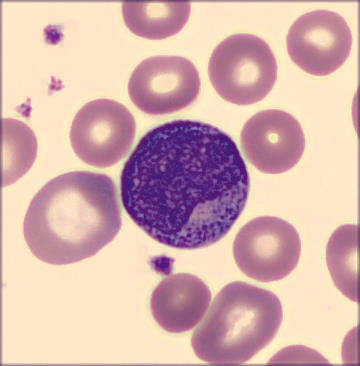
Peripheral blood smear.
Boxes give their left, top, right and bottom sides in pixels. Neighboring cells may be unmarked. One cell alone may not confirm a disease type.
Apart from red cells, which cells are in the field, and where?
Myelocyte: left=118, top=117, right=252, bottom=251